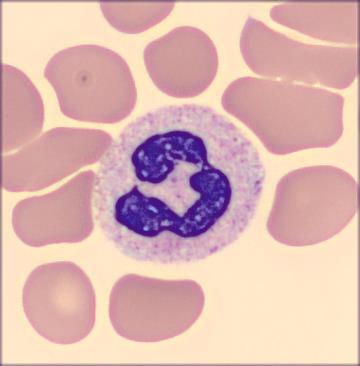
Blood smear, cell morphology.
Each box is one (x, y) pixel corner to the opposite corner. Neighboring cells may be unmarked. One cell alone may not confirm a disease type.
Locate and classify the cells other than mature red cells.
Neutrophil: (94, 102) to (264, 268)